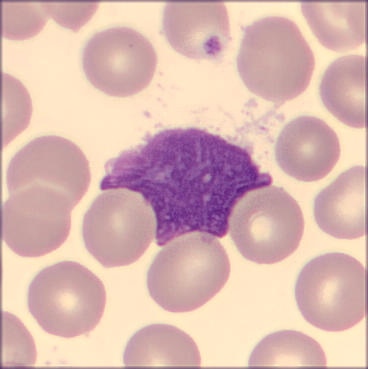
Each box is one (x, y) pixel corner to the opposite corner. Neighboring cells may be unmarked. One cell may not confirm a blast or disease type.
Peripheral blood smear.
Lysed cell: (100, 124) to (265, 249)